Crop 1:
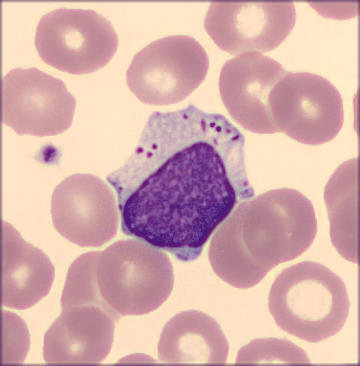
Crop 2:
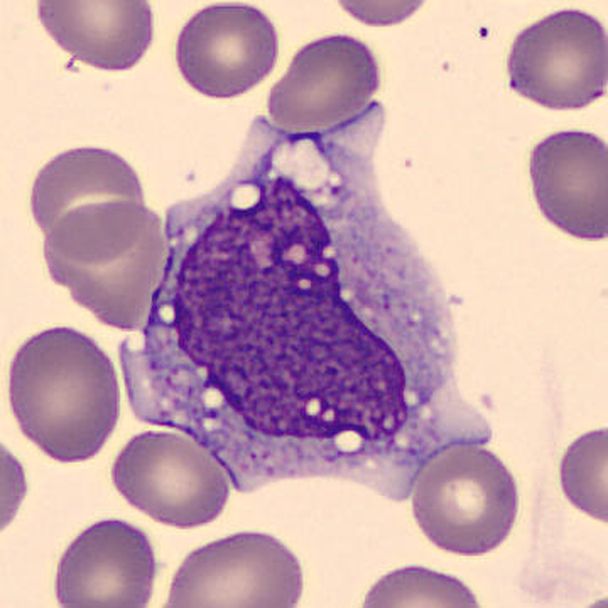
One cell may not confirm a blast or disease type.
Separate pictures from peripheral blood smears.
Crop 1: large granular lymphocyte
Crop 2: monocyte